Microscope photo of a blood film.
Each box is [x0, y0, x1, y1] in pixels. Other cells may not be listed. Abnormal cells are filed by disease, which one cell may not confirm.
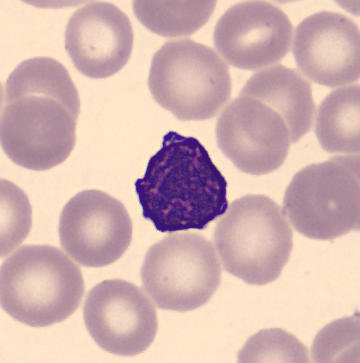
[133, 129, 228, 234]: Sézary cell